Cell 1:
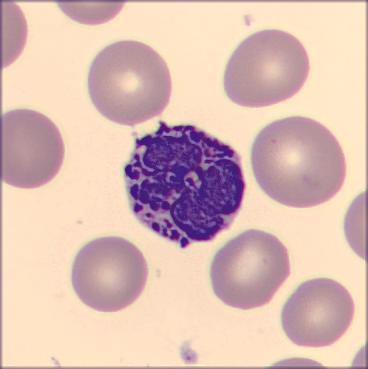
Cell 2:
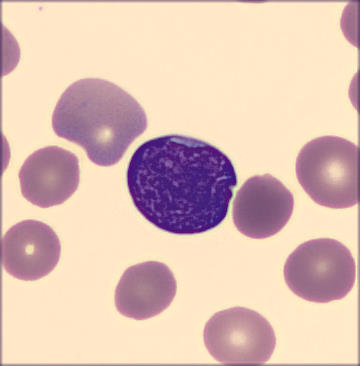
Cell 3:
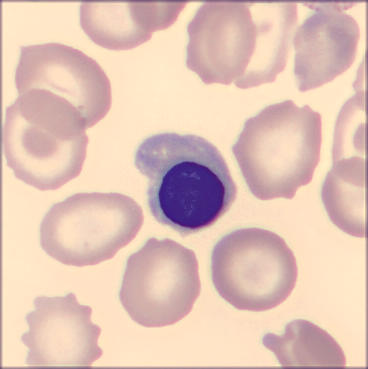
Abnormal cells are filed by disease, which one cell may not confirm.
Cells from blood smears; they may come from different patients.
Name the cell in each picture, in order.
Cell 1: basophil
Cell 2: follicular lymphoma cell
Cell 3: erythroblast